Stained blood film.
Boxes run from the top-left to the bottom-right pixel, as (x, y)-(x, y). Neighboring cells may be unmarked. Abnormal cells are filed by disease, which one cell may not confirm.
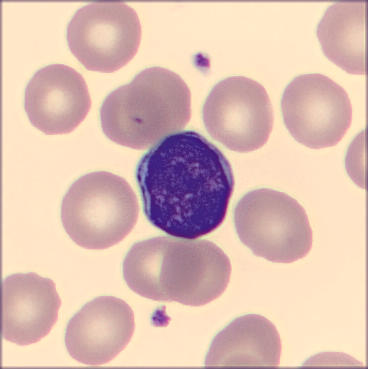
(135, 128)-(235, 239): chronic lymphocytic leukemia cell